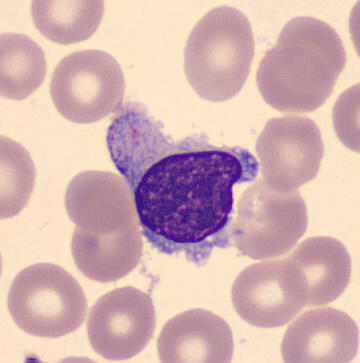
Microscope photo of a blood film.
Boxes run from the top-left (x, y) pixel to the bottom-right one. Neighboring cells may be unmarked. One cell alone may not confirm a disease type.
Hyperbasophilic/activated lymphocyte: (107, 101) to (252, 265)